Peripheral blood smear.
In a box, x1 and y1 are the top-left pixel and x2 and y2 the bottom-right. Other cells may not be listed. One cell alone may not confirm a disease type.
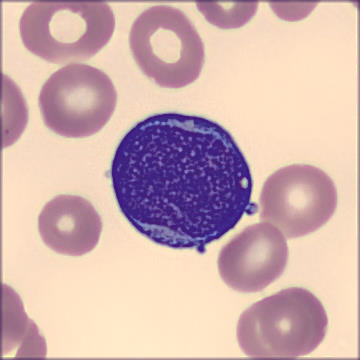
x1=108 y1=109 x2=254 y2=253: undifferentiated blast